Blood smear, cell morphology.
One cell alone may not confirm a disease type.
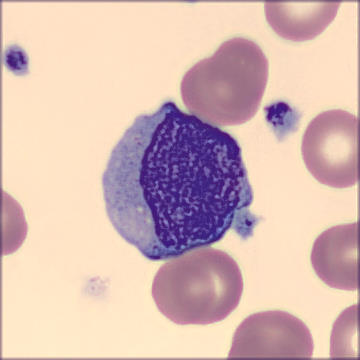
Classified as a myeloblast.